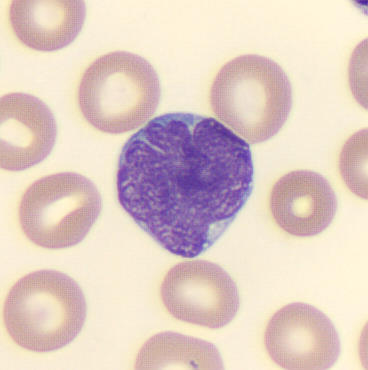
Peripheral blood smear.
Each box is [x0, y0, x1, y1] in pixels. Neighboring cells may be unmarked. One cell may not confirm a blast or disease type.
[114, 106, 258, 258]: lymphoblast